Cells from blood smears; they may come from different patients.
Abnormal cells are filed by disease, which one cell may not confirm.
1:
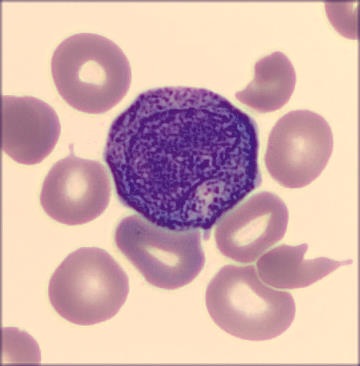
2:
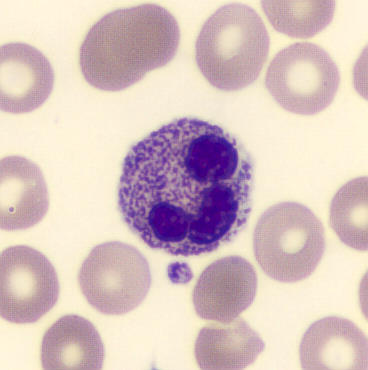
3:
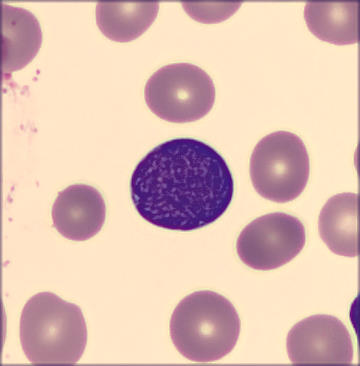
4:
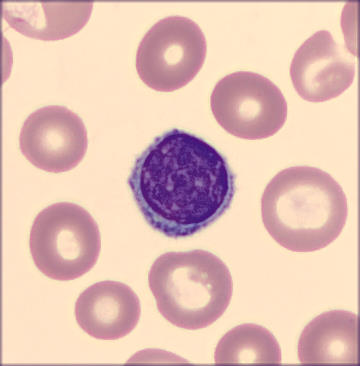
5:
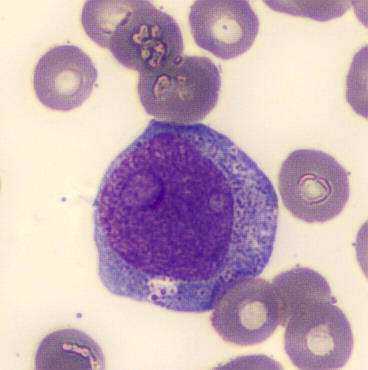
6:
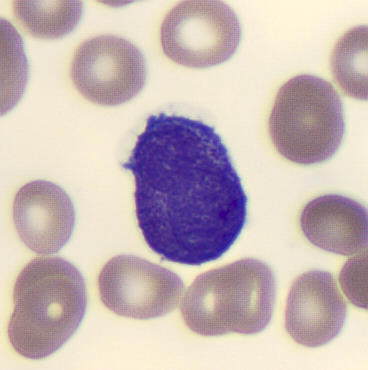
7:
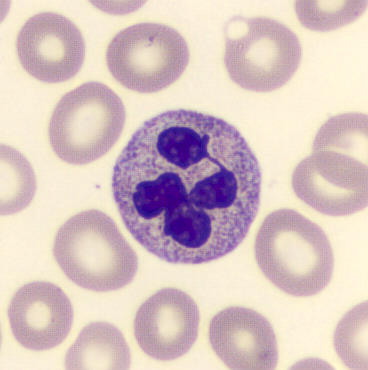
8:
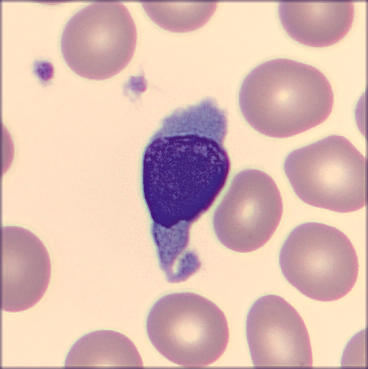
1: myelocyte
2: neutrophil
3: follicular lymphoma cell
4: chronic lymphocytic leukemia cell
5: monoblast
6: acute promyelocytic leukemia (AML-M3) cell
7: neutrophil
8: lymphocyte